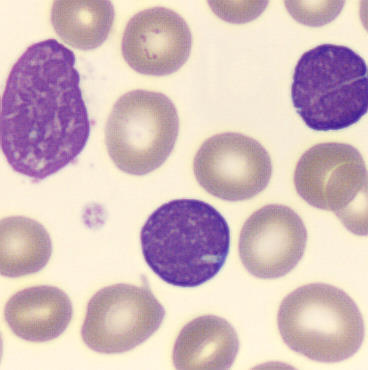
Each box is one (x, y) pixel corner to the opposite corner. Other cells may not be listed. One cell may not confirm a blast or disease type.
Microscope photo of a blood film.
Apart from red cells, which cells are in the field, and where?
3 cells are marked: follicular lymphoma cell (2) and lysed cell (1).
Lysed cell: (0, 39) to (82, 179)
Follicular lymphoma cell: (137, 195) to (233, 290)
Follicular lymphoma cell: (287, 40) to (367, 132)